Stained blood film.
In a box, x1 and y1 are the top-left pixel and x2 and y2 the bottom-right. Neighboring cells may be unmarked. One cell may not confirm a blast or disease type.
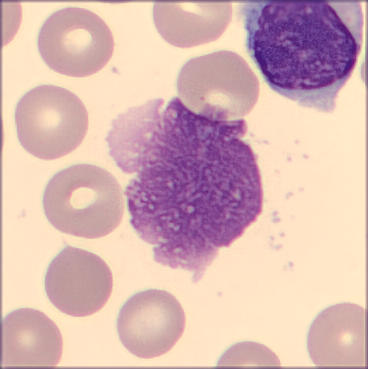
x1=115 y1=97 x2=264 y2=276: lysed cell
x1=229 y1=0 x2=355 y2=94: marginal zone lymphoma cell